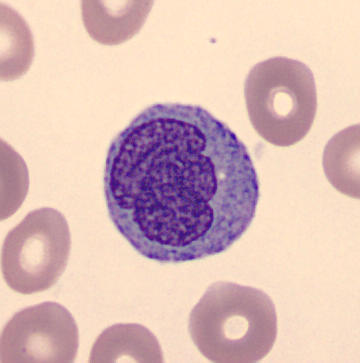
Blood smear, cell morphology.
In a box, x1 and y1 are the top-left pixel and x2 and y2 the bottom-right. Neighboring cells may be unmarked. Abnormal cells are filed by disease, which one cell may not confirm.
x1=100 y1=100 x2=260 y2=265: monoblast